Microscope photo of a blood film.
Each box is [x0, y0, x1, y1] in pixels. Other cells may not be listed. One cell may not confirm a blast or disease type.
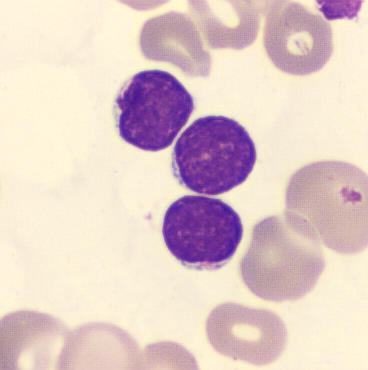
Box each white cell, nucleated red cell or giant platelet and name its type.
3 cells are marked: follicular lymphoma cell (3).
Follicular lymphoma cell: [112, 65, 194, 150]
Follicular lymphoma cell: [160, 192, 244, 272]
Follicular lymphoma cell: [170, 114, 257, 196]